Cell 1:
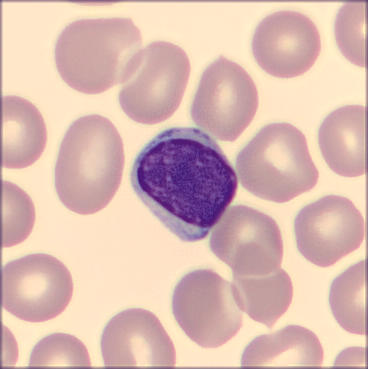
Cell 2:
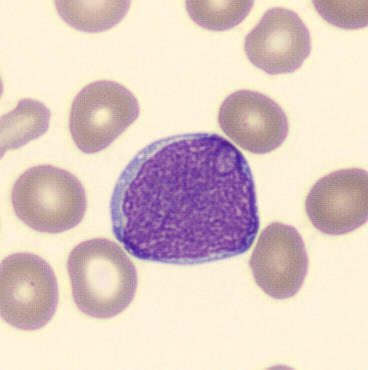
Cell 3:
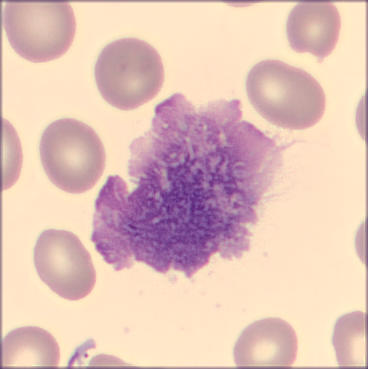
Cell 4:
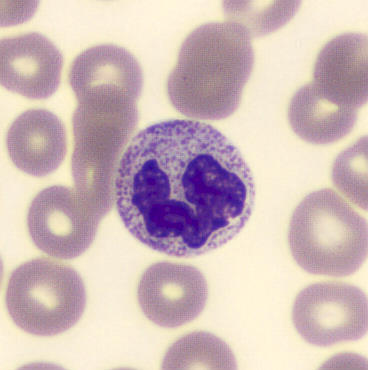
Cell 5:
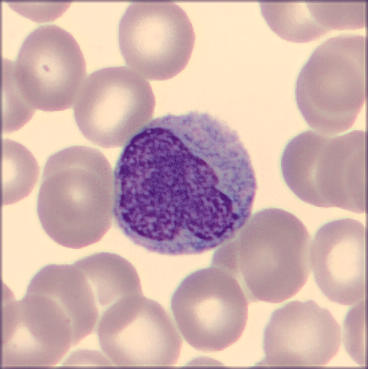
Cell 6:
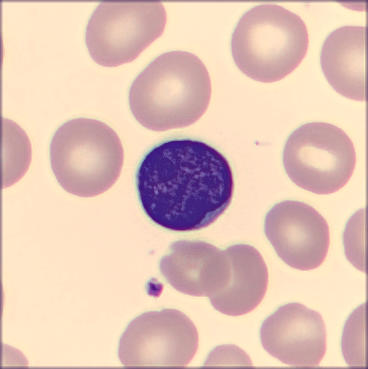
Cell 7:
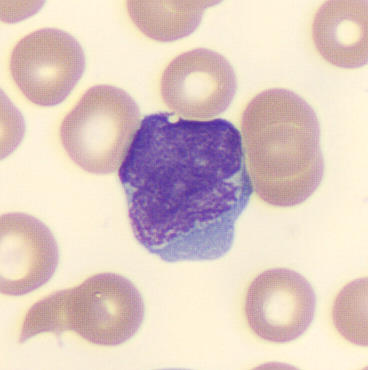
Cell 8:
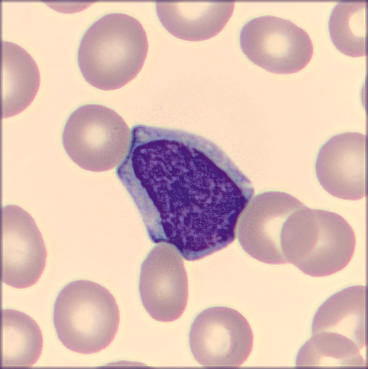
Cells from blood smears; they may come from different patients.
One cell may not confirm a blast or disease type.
Cell 1: chronic lymphocytic leukemia cell
Cell 2: myeloblast
Cell 3: lysed cell
Cell 4: neutrophil
Cell 5: monocyte
Cell 6: chronic lymphocytic leukemia cell
Cell 7: lymphoblast
Cell 8: chronic lymphocytic leukemia cell